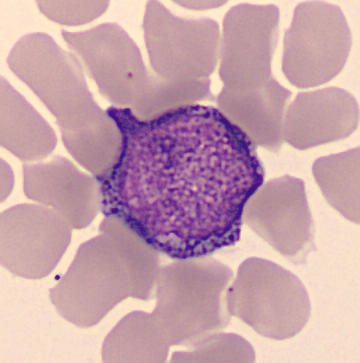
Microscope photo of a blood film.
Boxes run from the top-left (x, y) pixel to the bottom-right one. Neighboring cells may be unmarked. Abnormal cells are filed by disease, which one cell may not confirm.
Myelocyte: (94, 102) to (262, 261)